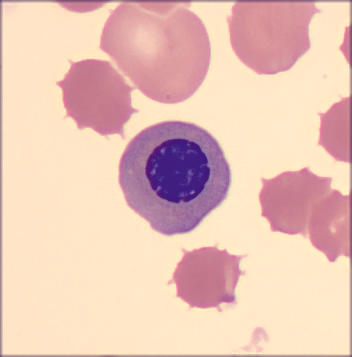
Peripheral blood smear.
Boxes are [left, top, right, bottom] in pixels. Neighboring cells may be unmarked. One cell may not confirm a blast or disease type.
[120, 117, 232, 235]: erythroblast